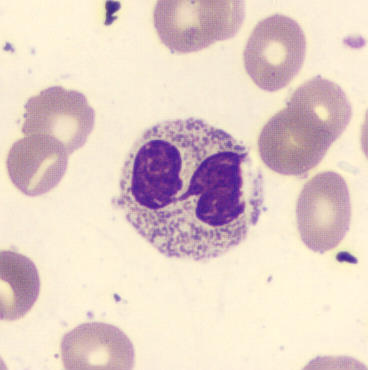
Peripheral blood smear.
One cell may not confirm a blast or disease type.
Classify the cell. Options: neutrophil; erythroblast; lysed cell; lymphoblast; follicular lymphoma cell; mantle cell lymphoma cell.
The cell is a neutrophil.